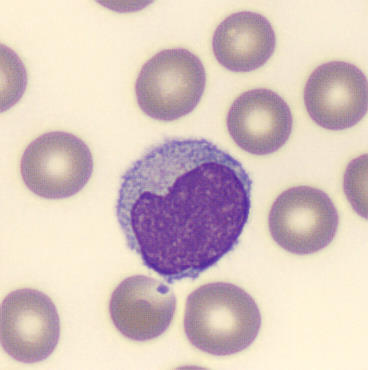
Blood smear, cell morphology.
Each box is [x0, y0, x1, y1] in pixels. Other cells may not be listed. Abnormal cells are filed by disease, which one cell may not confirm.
Large granular lymphocyte: [112, 135, 255, 284]